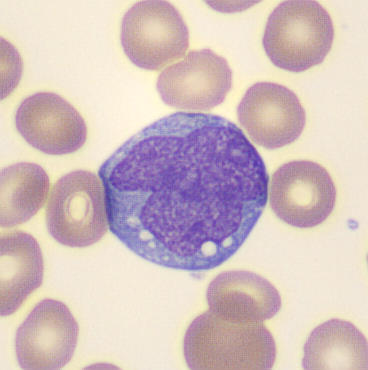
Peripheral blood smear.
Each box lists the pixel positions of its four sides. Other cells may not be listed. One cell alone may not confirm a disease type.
left=93, top=102, right=273, bottom=277: myeloblast